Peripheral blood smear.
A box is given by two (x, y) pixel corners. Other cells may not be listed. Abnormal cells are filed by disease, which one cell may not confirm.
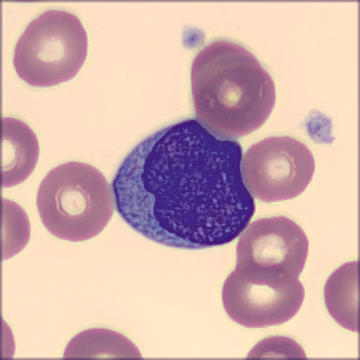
Myeloblast: (110, 117)-(257, 253)